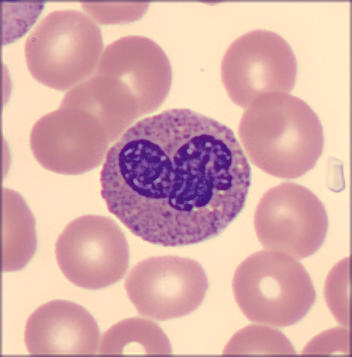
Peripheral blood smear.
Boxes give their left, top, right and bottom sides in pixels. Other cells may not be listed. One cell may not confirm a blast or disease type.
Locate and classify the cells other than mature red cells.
Eosinophil: left=2, top=1, right=47, bottom=45
Eosinophil: left=100, top=105, right=252, bottom=248